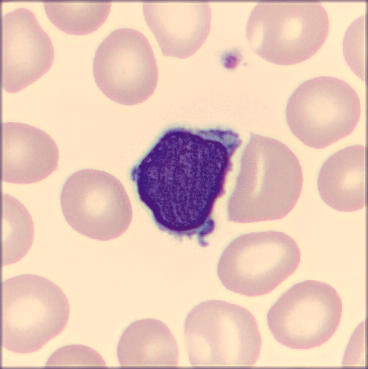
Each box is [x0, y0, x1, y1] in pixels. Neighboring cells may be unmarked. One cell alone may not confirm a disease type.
Peripheral blood smear.
Sézary cell: [129, 122, 240, 239]